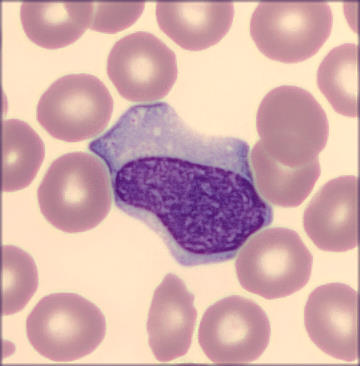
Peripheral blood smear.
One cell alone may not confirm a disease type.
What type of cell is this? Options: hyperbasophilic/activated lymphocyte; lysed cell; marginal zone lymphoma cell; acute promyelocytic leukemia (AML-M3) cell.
Hyperbasophilic/activated lymphocyte.